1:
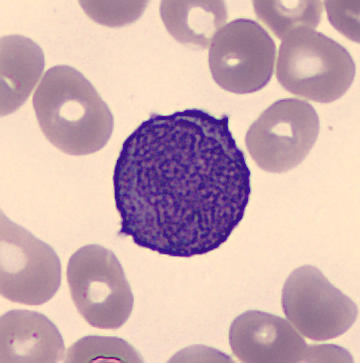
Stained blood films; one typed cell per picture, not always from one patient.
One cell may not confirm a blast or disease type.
Acute promyelocytic leukemia (AML-M3) cell.
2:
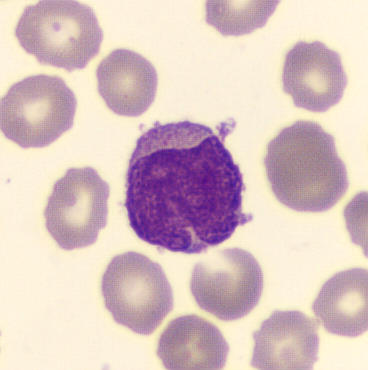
Acute promyelocytic leukemia (AML-M3) cell.
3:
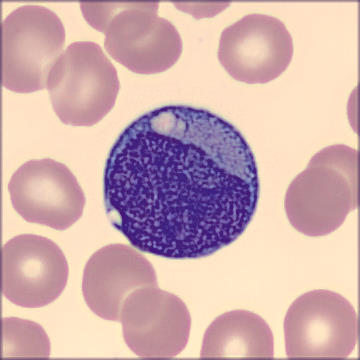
Myeloblast.